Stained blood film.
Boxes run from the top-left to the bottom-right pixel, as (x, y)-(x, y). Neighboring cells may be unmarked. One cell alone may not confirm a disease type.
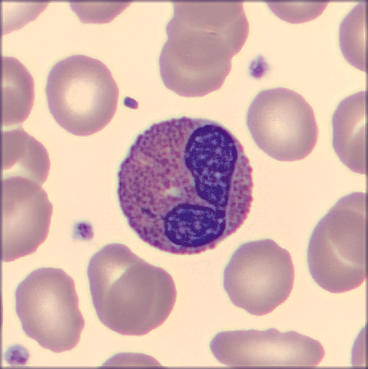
(114, 114)-(255, 258): eosinophil